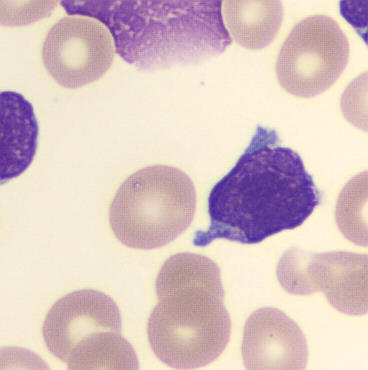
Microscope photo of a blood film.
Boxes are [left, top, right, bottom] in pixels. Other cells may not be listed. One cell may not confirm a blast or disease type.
Lysed cell: [51, 0, 240, 66]
Lymphocyte: [205, 125, 320, 246]